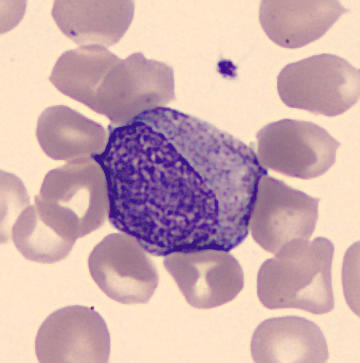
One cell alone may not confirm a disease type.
Microscope photo of a blood film.
Cell type: myelocyte.